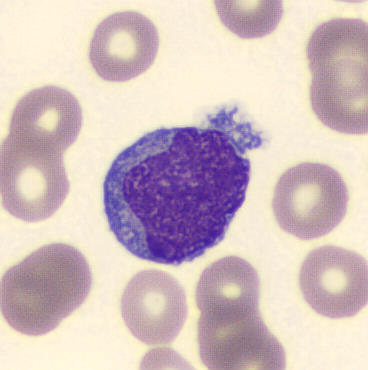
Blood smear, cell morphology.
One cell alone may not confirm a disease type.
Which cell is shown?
Undifferentiated blast.